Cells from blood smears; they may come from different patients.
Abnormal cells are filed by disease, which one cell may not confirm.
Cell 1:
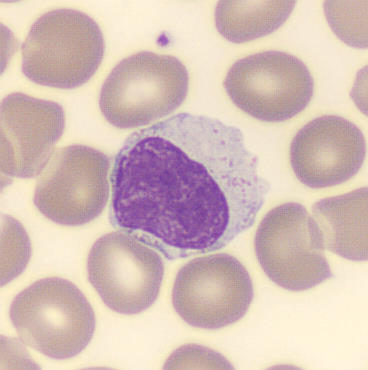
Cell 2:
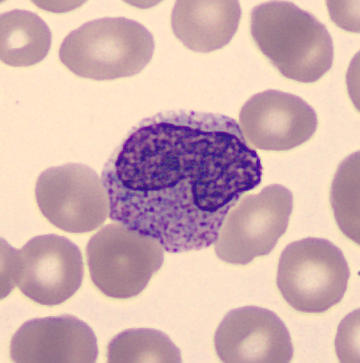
Cell 1: large granular lymphocyte
Cell 2: metamyelocyte